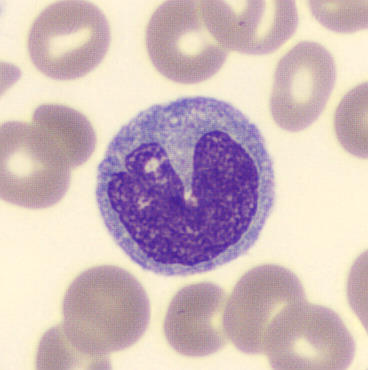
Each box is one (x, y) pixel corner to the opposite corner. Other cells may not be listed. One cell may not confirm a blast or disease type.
Stained blood film.
(92, 92) to (281, 279): monocyte